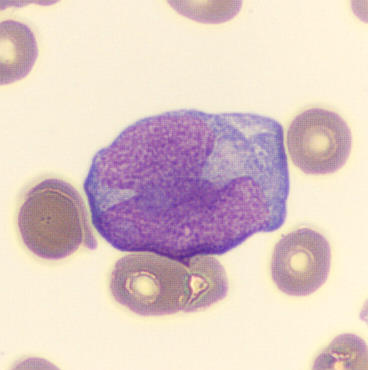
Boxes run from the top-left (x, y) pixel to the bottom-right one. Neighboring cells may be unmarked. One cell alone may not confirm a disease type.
Peripheral blood smear.
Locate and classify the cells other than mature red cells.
Acute promyelocytic leukemia (AML-M3) cell: (83, 102) to (290, 259)